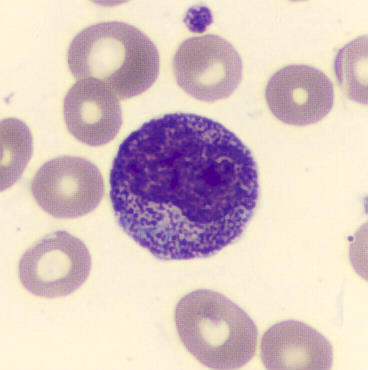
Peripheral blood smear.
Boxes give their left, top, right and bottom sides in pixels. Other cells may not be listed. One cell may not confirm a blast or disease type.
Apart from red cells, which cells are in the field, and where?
Metamyelocyte: left=106, top=110, right=264, bottom=263